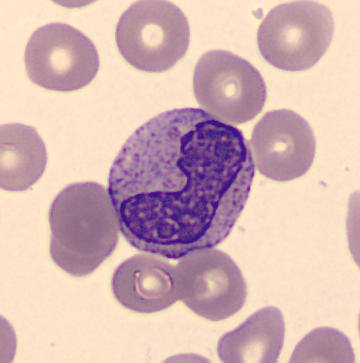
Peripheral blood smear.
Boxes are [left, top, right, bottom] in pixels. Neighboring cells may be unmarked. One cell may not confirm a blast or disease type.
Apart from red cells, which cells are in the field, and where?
Metamyelocyte: [106, 106, 257, 261]